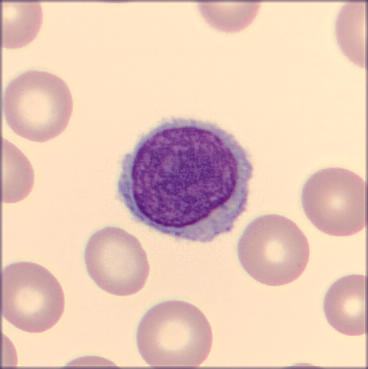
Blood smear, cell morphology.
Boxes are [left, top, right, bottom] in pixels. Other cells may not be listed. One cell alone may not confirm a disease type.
Marginal zone lymphoma cell: [116, 116, 253, 244]